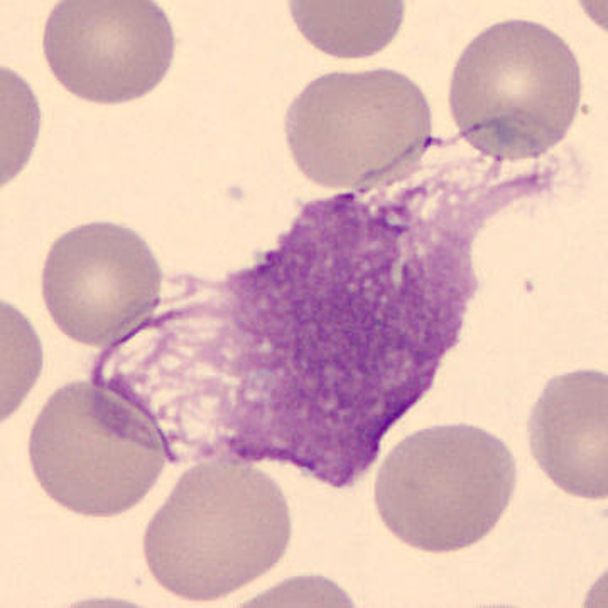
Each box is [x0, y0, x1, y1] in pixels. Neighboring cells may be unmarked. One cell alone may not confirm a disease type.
Microscope photo of a blood film.
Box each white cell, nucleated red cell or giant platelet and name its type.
Lysed cell: [79, 194, 492, 491]